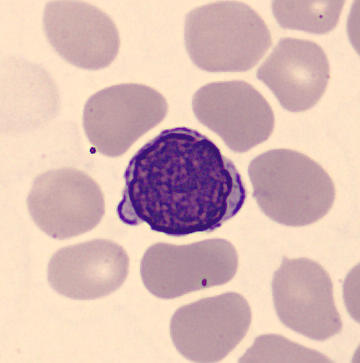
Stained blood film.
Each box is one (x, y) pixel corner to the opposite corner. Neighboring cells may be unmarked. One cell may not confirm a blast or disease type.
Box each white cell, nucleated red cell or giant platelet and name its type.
Sézary cell: (119, 124) to (245, 239)